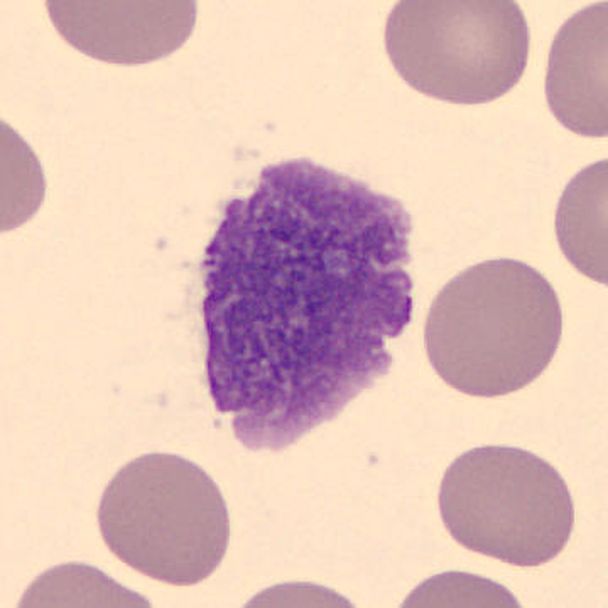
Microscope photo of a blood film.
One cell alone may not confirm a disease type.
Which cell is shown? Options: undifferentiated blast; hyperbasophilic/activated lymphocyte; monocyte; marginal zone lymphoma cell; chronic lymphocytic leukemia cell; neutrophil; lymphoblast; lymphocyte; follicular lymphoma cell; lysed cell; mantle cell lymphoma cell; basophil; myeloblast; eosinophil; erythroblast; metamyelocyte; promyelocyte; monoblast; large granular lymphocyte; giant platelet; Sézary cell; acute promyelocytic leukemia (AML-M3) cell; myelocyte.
Lysed cell.